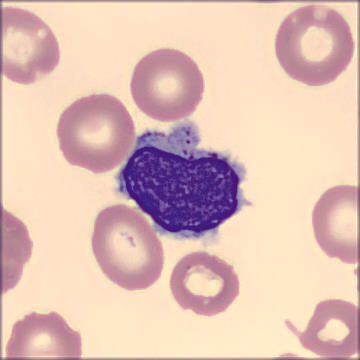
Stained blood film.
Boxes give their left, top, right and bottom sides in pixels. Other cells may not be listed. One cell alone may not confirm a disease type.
Large granular lymphocyte: left=117, top=121, right=248, bottom=241